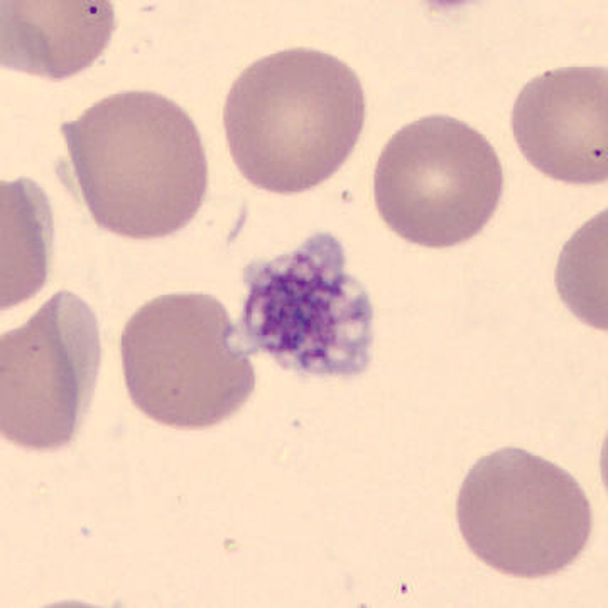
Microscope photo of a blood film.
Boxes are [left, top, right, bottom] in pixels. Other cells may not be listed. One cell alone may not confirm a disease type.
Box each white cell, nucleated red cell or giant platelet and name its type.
Giant platelet: [236, 235, 379, 382]